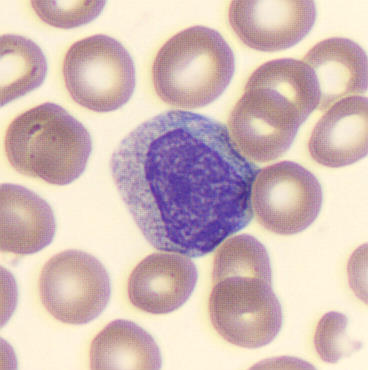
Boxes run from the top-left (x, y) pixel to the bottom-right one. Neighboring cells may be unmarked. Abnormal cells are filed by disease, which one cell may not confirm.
Blood smear, cell morphology.
Myelocyte: (107, 103) to (259, 260)